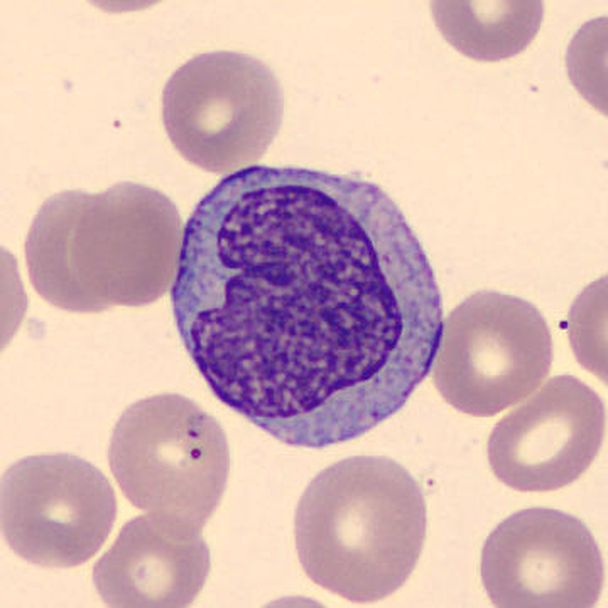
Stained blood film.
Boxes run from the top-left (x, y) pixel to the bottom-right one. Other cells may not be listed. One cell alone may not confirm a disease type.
Monoblast: (168, 161) to (447, 452)